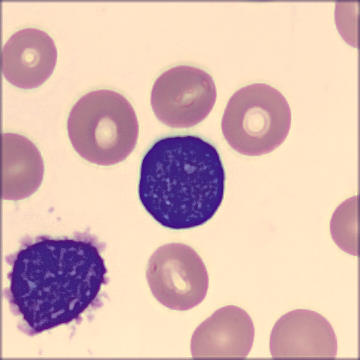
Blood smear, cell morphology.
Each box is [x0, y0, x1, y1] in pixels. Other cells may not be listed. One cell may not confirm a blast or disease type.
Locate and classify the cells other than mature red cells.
Lysed cell: [0, 210, 112, 326]
Lymphoblast: [136, 132, 227, 232]